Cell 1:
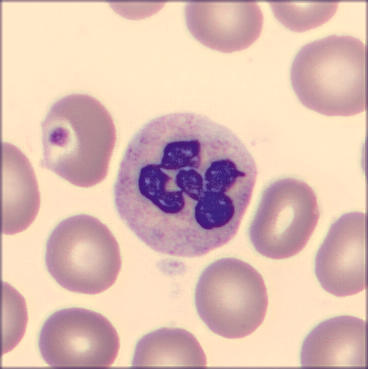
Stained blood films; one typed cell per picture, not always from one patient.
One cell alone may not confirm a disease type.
Neutrophil.
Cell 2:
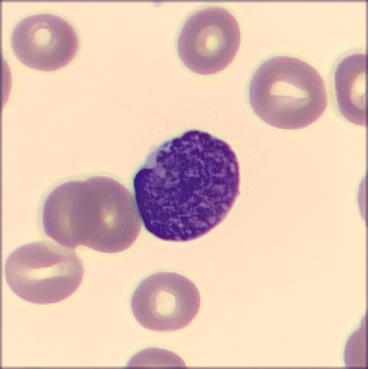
Lymphoblast.
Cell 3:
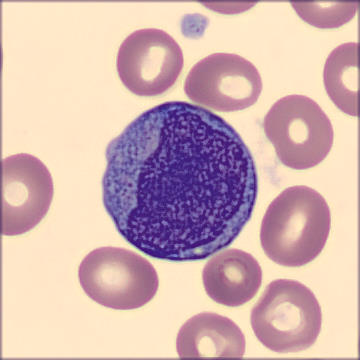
Acute promyelocytic leukemia (AML-M3) cell.